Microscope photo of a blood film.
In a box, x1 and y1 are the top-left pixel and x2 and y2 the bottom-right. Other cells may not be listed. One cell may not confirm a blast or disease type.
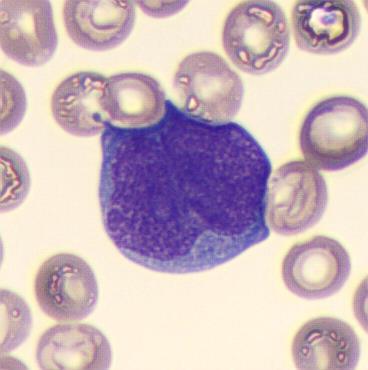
Acute promyelocytic leukemia (AML-M3) cell: x1=95 y1=95 x2=276 y2=280